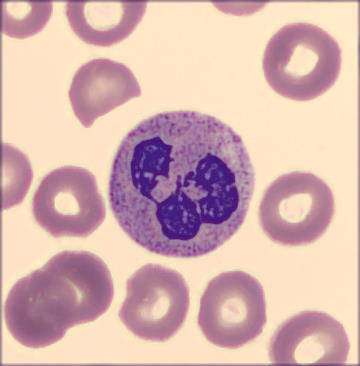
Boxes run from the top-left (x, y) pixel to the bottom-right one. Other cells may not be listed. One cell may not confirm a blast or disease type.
Blood smear, cell morphology.
Neutrophil: (107, 108) to (256, 260)